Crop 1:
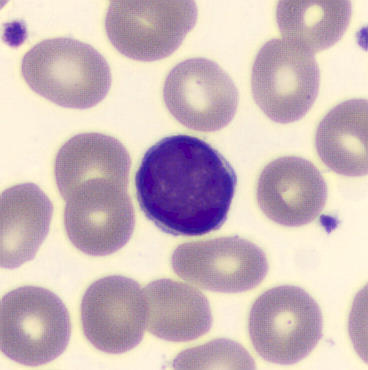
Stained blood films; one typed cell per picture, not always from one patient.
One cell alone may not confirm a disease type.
Chronic lymphocytic leukemia cell.
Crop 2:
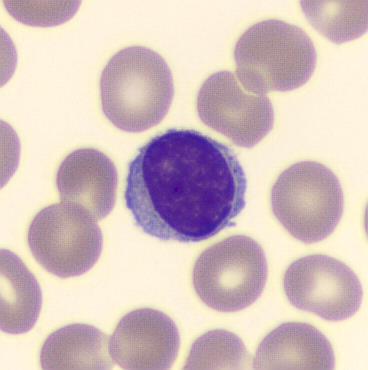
Lymphocyte.
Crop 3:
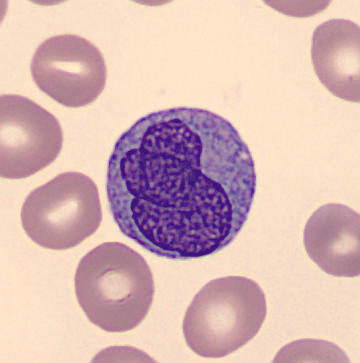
Monoblast.
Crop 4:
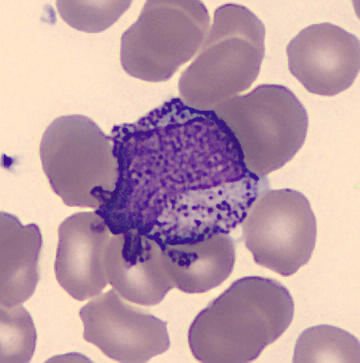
Metamyelocyte.